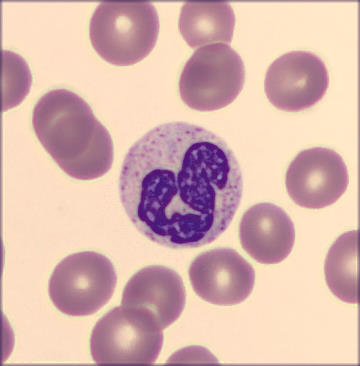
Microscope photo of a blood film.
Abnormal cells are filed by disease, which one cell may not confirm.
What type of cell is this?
Neutrophil.